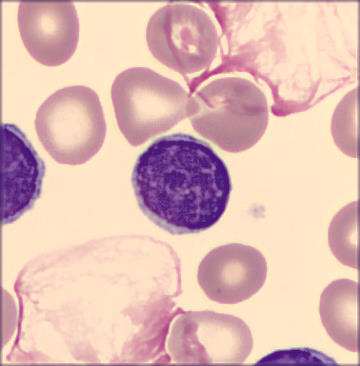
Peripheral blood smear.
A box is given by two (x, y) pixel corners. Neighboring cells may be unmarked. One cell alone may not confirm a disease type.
Chronic lymphocytic leukemia cell: (130, 132)-(232, 236)
Chronic lymphocytic leukemia cell: (232, 345)-(353, 365)